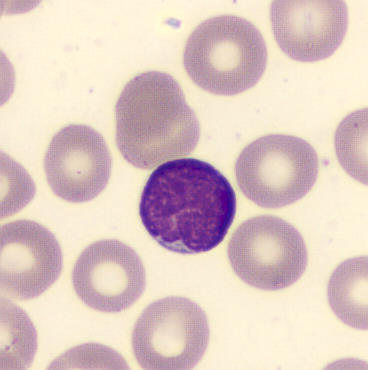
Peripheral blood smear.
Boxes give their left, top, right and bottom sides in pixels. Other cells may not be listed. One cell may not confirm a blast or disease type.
Mantle cell lymphoma cell: left=137, top=156, right=237, bottom=258